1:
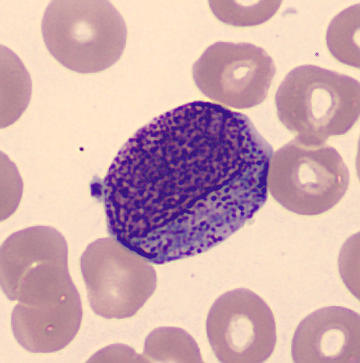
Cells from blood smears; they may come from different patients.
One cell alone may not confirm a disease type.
Promyelocyte.
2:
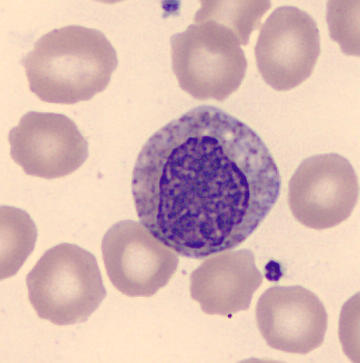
Myelocyte.